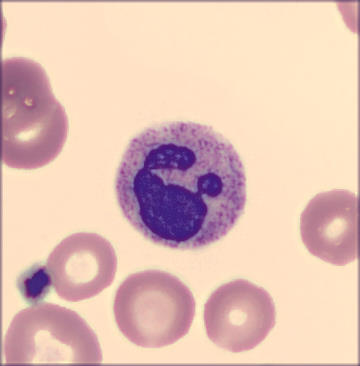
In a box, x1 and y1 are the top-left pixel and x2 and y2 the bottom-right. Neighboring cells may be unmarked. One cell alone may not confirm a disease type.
Stained blood film.
Neutrophil: x1=113 y1=118 x2=248 y2=252